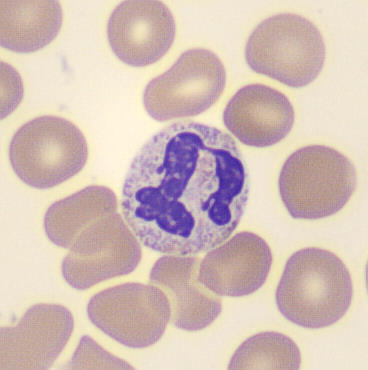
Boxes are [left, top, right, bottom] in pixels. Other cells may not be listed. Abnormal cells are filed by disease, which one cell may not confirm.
Stained blood film.
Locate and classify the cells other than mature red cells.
Neutrophil: [119, 117, 253, 257]